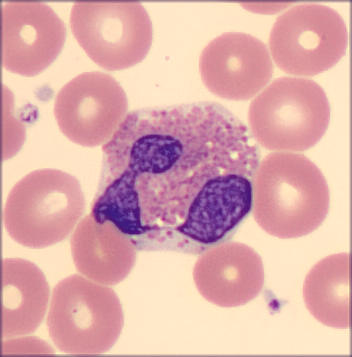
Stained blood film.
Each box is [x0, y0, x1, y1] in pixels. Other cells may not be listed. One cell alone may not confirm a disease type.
[92, 98, 255, 257]: eosinophil